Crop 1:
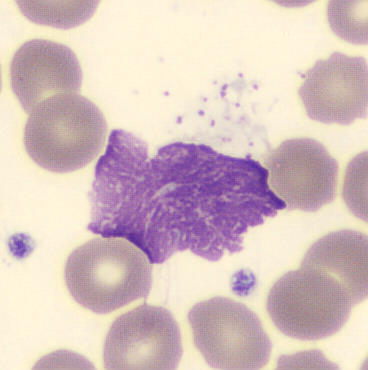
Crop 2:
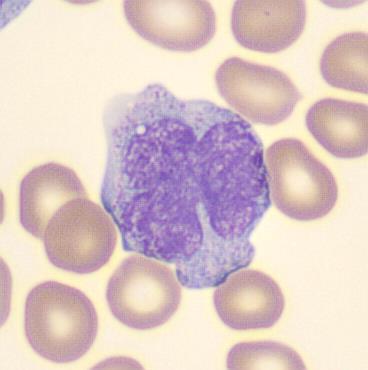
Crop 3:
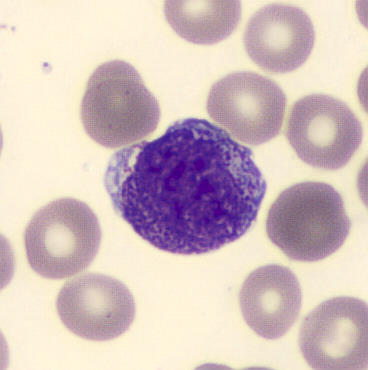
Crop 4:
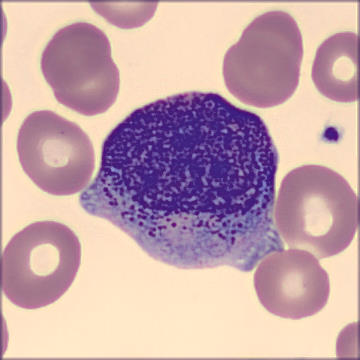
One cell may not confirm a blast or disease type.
Separate pictures from peripheral blood smears.
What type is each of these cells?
Crop 1: lysed cell
Crop 2: monocyte
Crop 3: promyelocyte
Crop 4: promyelocyte